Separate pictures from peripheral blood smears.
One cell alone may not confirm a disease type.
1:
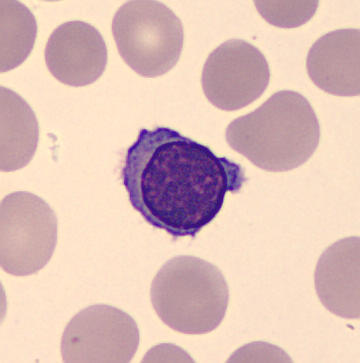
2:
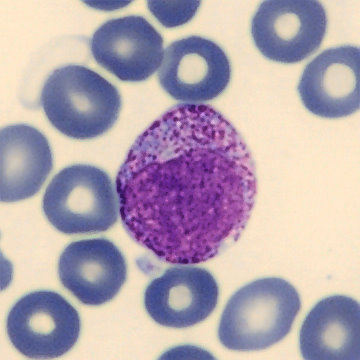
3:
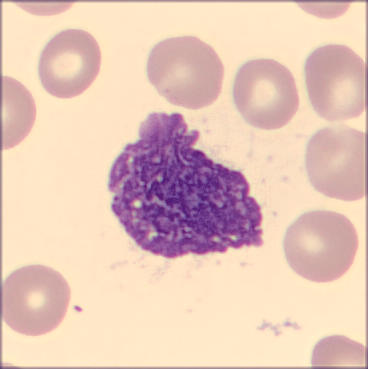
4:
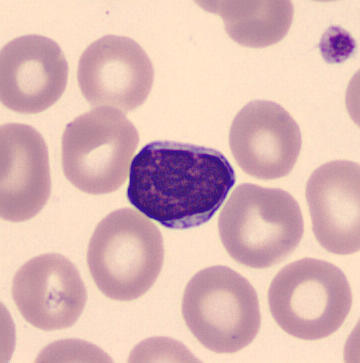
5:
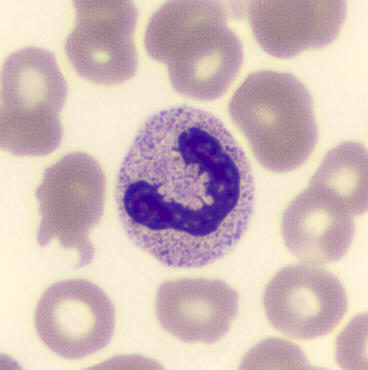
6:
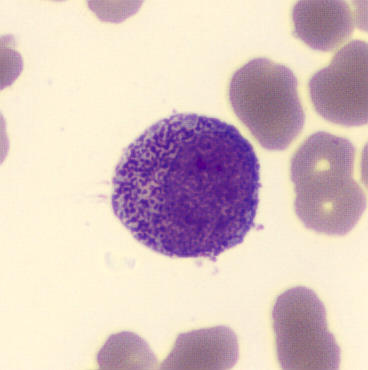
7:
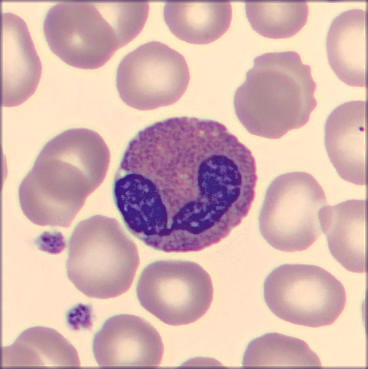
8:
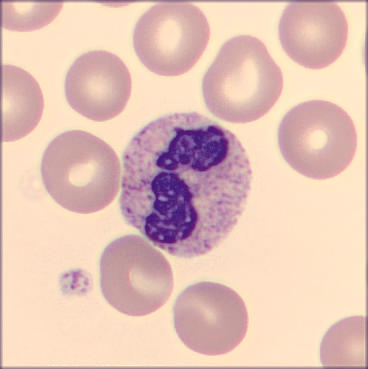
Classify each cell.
1: large granular lymphocyte
2: promyelocyte
3: lysed cell
4: chronic lymphocytic leukemia cell
5: neutrophil
6: acute promyelocytic leukemia (AML-M3) cell
7: eosinophil
8: neutrophil